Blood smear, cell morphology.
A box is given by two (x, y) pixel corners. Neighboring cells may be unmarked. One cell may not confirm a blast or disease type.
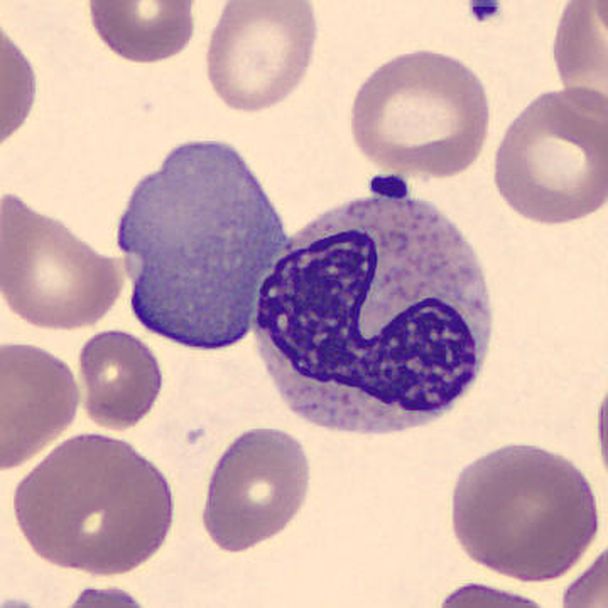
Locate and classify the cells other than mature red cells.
Metamyelocyte: (253, 177)-(495, 439)